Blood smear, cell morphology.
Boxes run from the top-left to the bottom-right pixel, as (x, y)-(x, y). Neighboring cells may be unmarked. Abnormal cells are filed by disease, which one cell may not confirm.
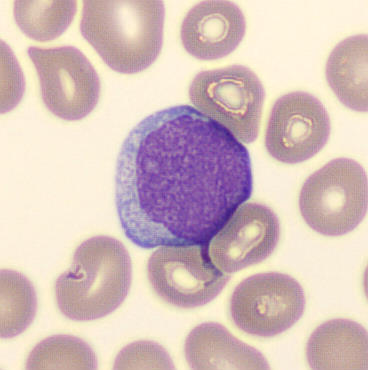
Monoblast: (108, 100)-(255, 250)